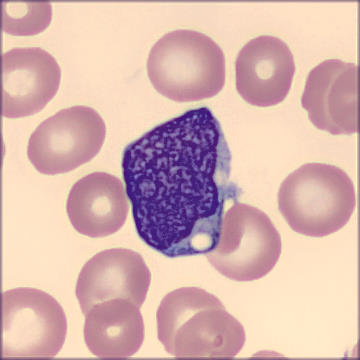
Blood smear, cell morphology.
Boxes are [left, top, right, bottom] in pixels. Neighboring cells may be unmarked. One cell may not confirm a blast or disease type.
[120, 105, 236, 259]: undifferentiated blast